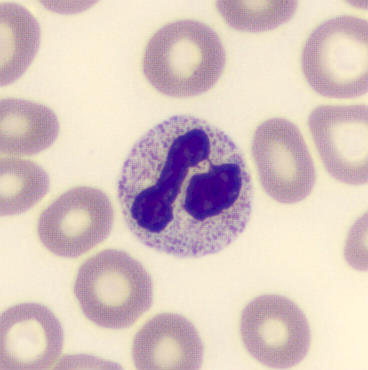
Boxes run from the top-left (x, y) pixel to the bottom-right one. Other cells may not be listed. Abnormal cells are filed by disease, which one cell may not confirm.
Peripheral blood smear.
(115, 112) to (257, 261): neutrophil